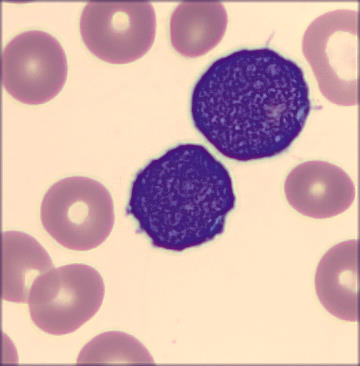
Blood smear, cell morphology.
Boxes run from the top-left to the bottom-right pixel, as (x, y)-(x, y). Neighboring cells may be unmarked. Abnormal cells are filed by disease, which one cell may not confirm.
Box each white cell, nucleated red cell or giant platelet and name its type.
Lymphoblast: (126, 140)-(236, 253)
Lymphoblast: (188, 45)-(311, 162)